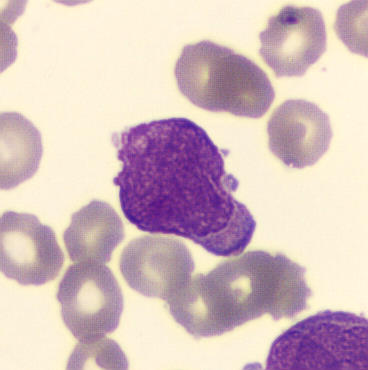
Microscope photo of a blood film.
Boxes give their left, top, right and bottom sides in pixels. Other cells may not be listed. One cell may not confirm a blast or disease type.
left=111, top=116, right=251, bottom=254: acute promyelocytic leukemia (AML-M3) cell